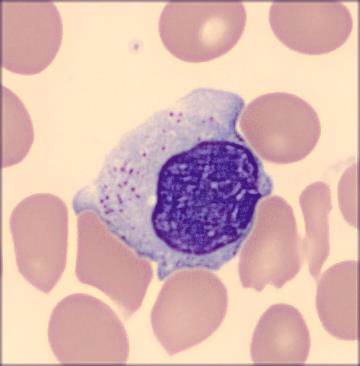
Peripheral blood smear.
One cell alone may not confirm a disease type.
Cell type: large granular lymphocyte.